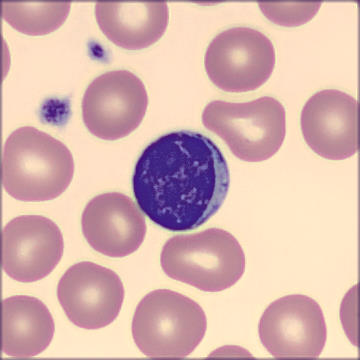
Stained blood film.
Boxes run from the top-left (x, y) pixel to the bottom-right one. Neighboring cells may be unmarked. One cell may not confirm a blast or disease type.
Chronic lymphocytic leukemia cell: (130, 127) to (231, 231)